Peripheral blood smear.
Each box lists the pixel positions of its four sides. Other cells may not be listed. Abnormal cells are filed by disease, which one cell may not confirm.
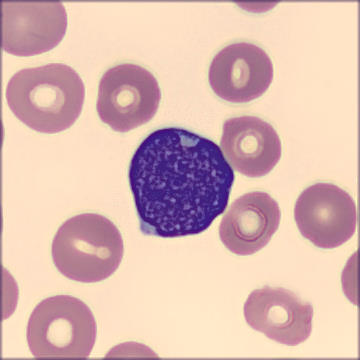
Lymphoblast: left=126, top=123, right=235, bottom=239